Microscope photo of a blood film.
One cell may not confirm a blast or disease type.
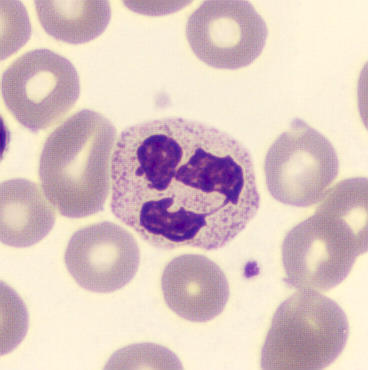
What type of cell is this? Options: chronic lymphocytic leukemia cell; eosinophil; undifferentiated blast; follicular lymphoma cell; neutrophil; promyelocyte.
The cell is a neutrophil.